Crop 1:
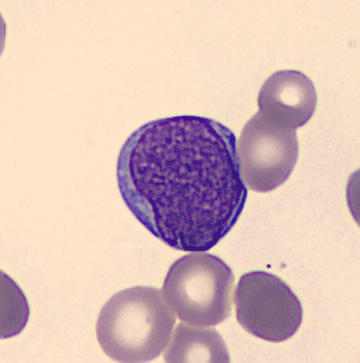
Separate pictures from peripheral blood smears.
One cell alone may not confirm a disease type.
Lymphoblast.
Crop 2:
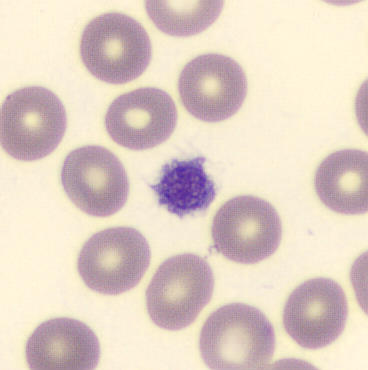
Giant platelet.
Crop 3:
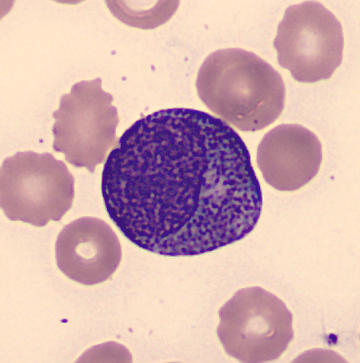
Promyelocyte.
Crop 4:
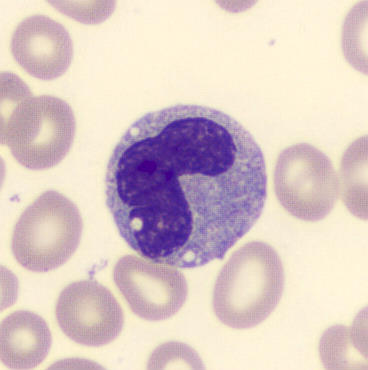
Monocyte.